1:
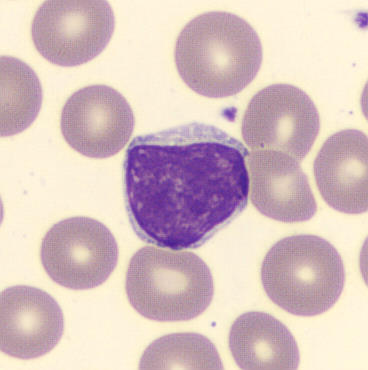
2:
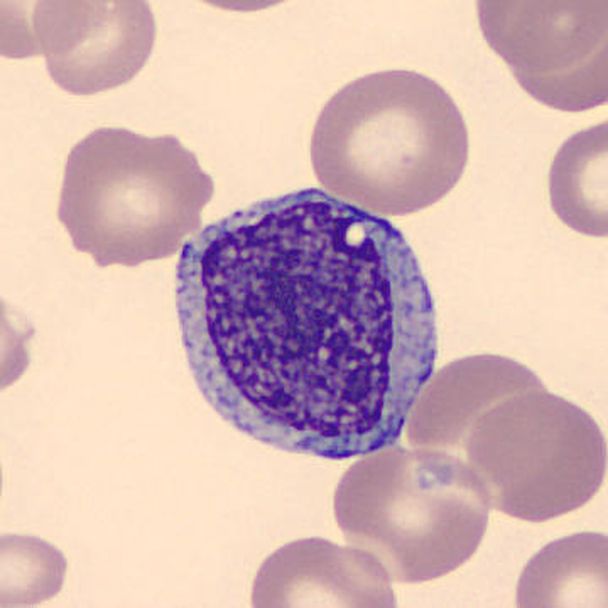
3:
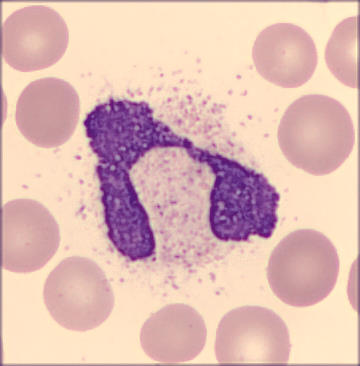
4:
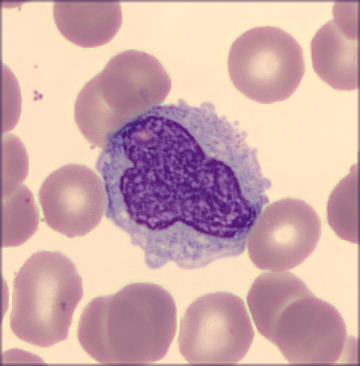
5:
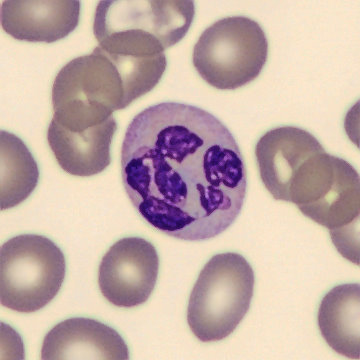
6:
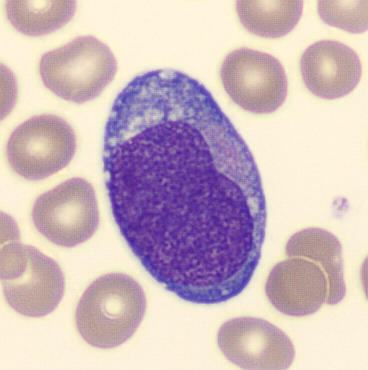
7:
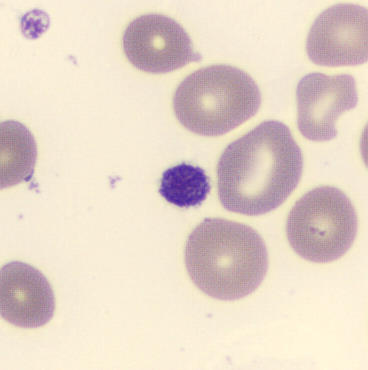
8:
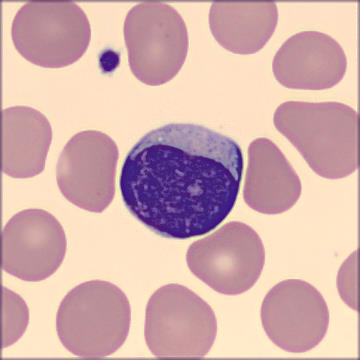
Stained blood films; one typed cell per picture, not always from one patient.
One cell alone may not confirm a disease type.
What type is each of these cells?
1: chronic lymphocytic leukemia cell
2: monoblast
3: lysed cell
4: monocyte
5: neutrophil
6: monoblast
7: giant platelet
8: chronic lymphocytic leukemia cell